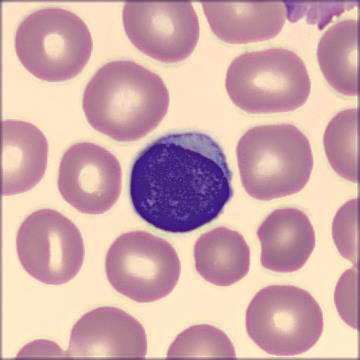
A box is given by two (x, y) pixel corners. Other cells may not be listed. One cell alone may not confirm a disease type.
Blood smear, cell morphology.
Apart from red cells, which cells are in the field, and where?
Chronic lymphocytic leukemia cell: (127, 129)-(234, 233)
Lysed cell: (274, 1)-(356, 31)